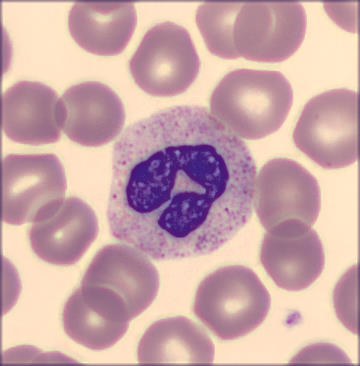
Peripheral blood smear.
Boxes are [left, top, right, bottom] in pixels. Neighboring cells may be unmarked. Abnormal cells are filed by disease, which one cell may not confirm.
Neutrophil: [106, 103, 256, 259]